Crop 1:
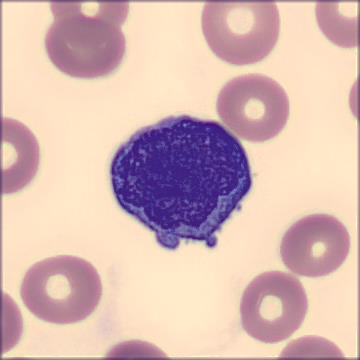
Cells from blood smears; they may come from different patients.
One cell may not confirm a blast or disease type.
Acute promyelocytic leukemia (AML-M3) cell.
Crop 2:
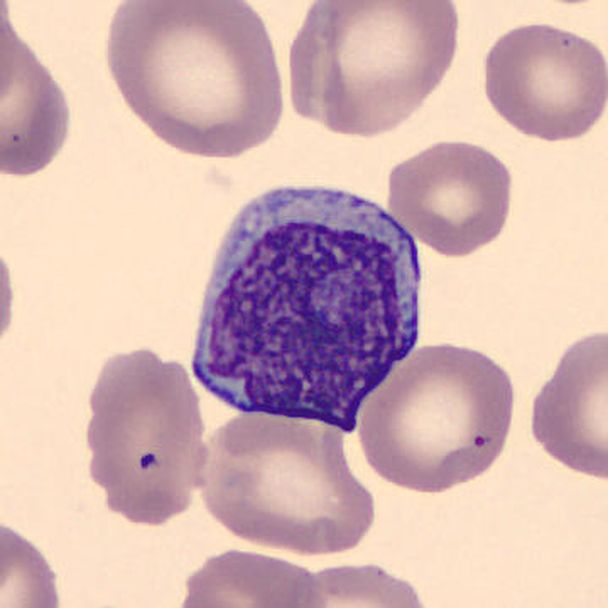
Myeloblast.
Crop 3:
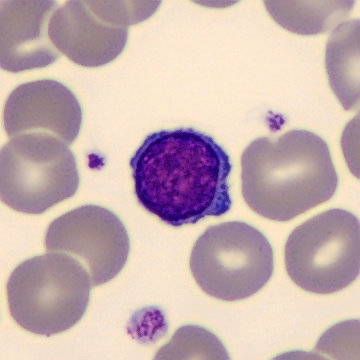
Lymphocyte.